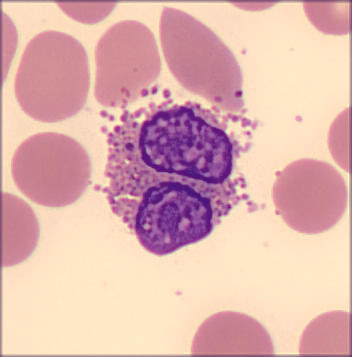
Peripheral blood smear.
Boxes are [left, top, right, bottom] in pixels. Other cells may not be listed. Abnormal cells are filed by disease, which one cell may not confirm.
Eosinophil: [103, 96, 253, 256]